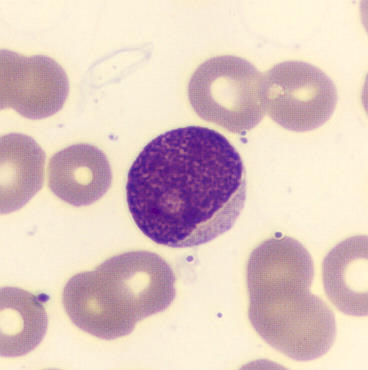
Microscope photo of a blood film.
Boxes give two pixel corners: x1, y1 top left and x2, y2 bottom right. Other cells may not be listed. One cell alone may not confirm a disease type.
Myeloblast: x1=123 y1=122 x2=250 y2=251